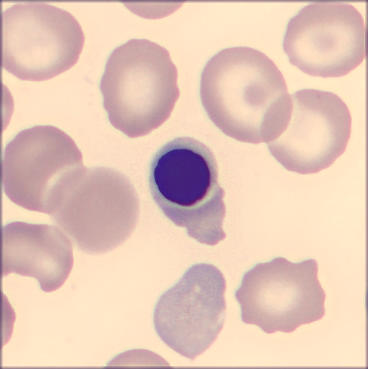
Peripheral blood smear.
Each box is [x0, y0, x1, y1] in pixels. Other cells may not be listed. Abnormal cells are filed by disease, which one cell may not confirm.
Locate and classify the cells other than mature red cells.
Erythroblast: [148, 134, 224, 244]